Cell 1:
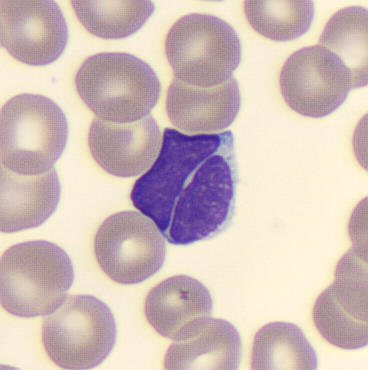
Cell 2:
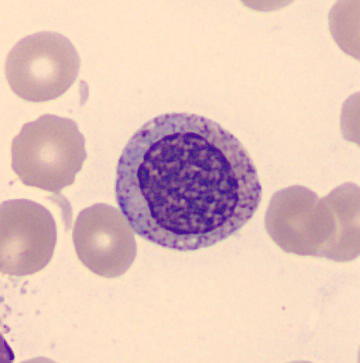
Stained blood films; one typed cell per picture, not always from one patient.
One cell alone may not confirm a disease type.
Cell 1: follicular lymphoma cell
Cell 2: myelocyte